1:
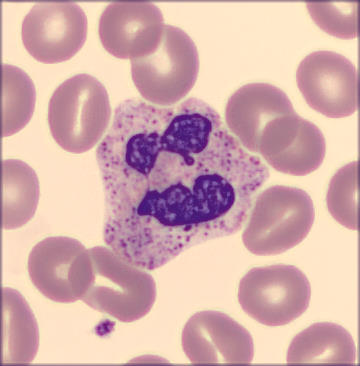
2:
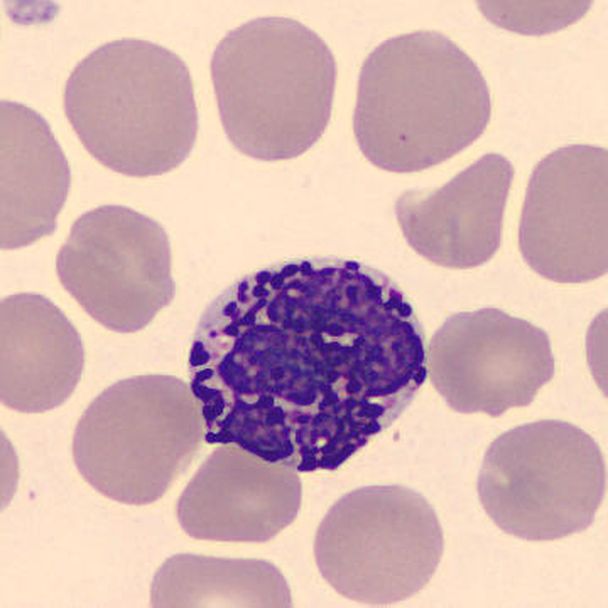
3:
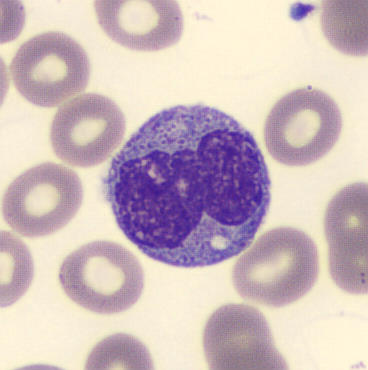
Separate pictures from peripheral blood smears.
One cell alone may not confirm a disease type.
1: neutrophil
2: basophil
3: monocyte